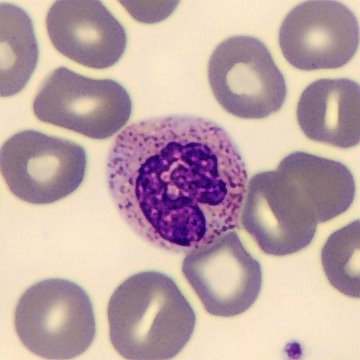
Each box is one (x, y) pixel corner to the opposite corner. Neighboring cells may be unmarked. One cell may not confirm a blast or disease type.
Peripheral blood smear.
(102, 112) to (251, 256): neutrophil